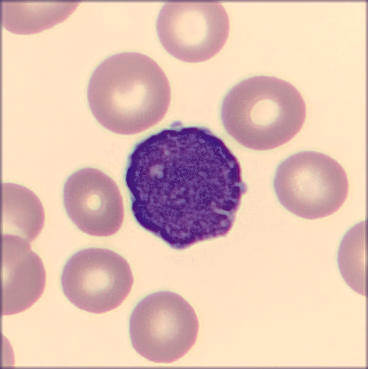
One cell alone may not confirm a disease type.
Peripheral blood smear.
The cell is a lymphoblast.